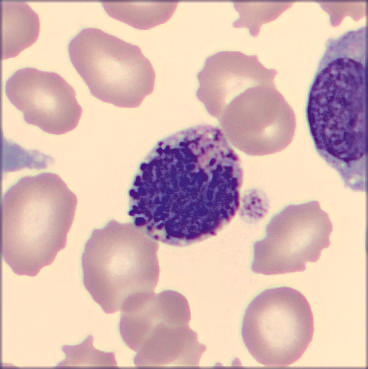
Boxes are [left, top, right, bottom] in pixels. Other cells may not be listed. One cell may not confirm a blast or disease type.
Microscope photo of a blood film.
Basophil: [126, 124, 242, 246]